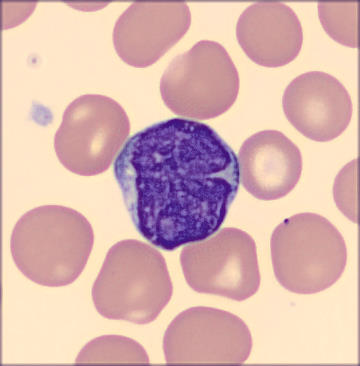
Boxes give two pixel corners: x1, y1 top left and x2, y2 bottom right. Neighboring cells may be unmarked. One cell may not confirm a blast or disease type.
Blood smear, cell morphology.
Follicular lymphoma cell: x1=111 y1=117 x2=241 y2=252